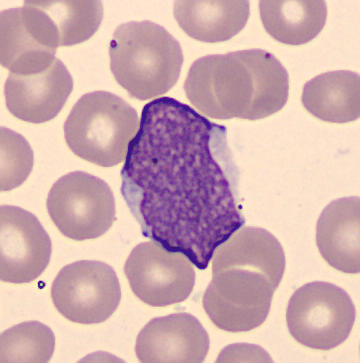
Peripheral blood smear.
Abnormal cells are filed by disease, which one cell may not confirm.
Classified as a mantle cell lymphoma cell.